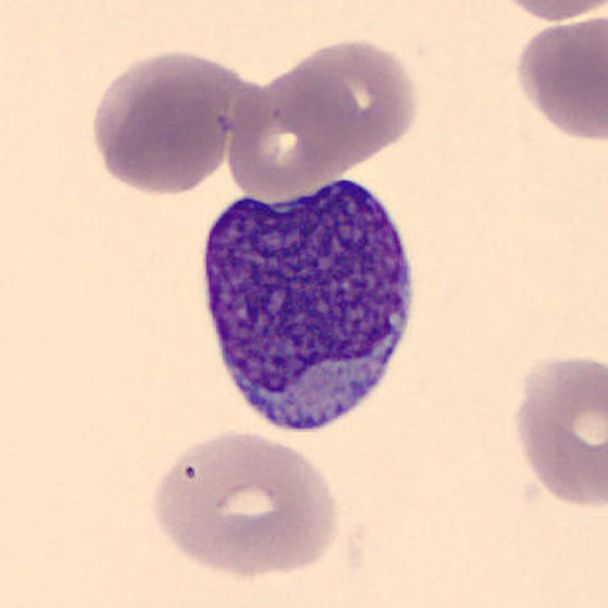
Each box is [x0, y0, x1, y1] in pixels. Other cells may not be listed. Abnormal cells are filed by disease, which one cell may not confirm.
Stained blood film.
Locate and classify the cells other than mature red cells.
Myeloblast: [202, 177, 419, 435]